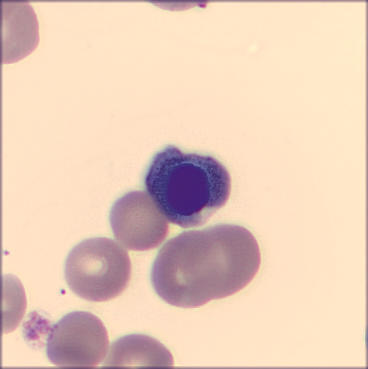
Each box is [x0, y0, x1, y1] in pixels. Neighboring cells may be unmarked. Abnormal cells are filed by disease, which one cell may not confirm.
Microscope photo of a blood film.
[141, 144, 232, 227]: erythroblast